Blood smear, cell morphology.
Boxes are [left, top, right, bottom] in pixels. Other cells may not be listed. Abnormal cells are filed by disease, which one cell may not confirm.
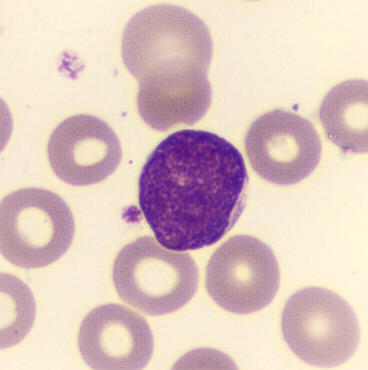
Myeloblast or undifferentiated blast (labeled differently on repeated readings): [136, 126, 250, 252]